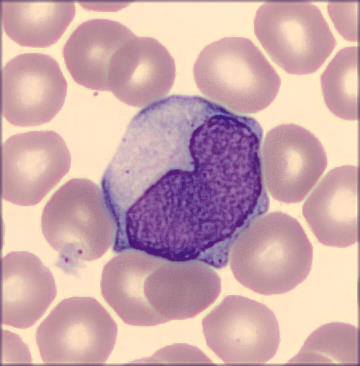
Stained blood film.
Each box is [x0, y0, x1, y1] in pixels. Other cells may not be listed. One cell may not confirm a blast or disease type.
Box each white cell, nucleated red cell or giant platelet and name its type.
Monocyte: [99, 92, 269, 269]